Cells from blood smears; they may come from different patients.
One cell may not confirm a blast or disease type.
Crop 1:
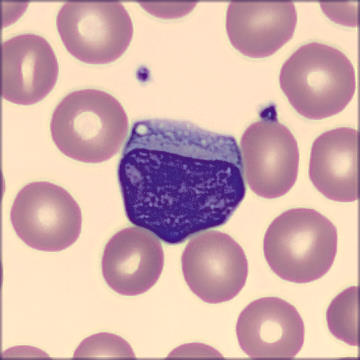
Chronic lymphocytic leukemia cell.
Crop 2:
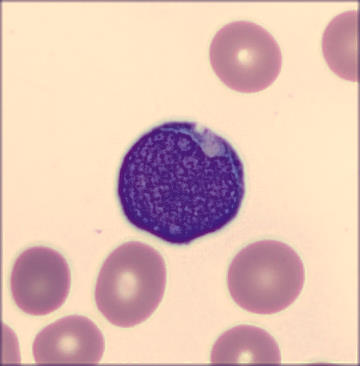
Lymphoblast.
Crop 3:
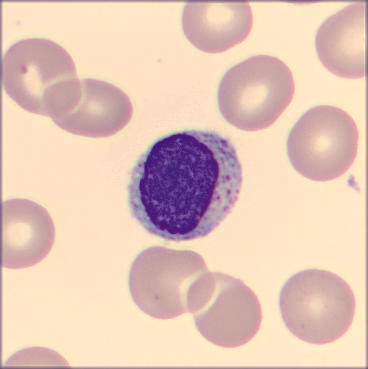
Large granular lymphocyte.
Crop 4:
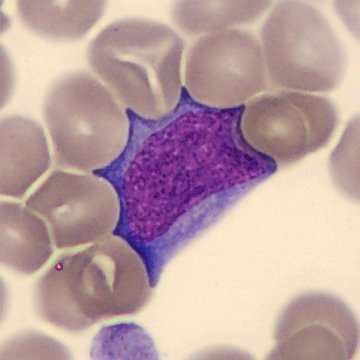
Undifferentiated blast.